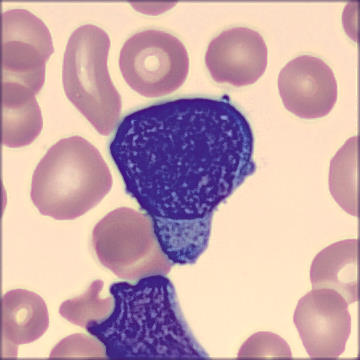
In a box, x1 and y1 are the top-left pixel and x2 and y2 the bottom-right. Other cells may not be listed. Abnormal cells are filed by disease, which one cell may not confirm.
Stained blood film.
x1=109 y1=95 x2=257 y2=264: lymphoblast